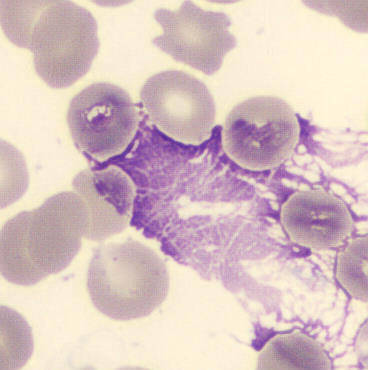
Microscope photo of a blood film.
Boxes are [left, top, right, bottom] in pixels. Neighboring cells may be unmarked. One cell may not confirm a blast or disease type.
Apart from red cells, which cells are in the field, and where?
Lysed cell: [116, 132, 368, 294]